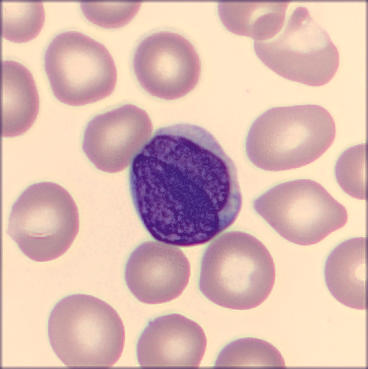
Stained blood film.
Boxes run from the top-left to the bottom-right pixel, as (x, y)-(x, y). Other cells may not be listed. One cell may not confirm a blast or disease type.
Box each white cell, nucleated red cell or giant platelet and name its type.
Sézary cell: (127, 122)-(242, 247)